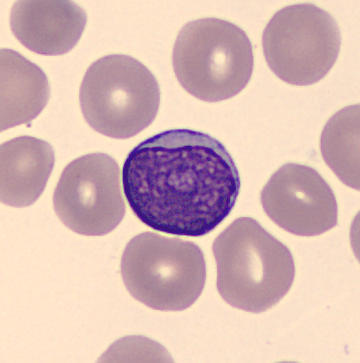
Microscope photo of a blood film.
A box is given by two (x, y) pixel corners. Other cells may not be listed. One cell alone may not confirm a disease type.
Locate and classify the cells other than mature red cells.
Chronic lymphocytic leukemia cell: (120, 126)-(241, 237)